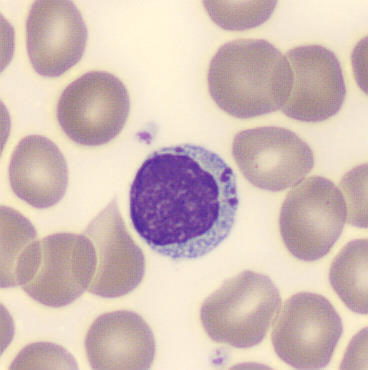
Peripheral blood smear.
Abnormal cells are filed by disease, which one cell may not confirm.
Classified as a large granular lymphocyte.